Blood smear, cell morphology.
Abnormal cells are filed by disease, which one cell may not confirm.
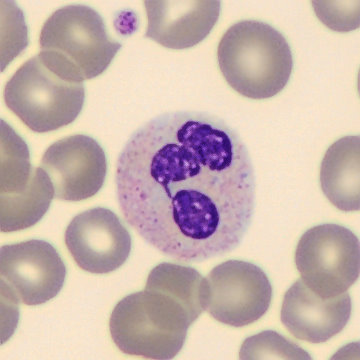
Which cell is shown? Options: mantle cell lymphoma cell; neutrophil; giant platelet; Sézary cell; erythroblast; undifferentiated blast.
Neutrophil.